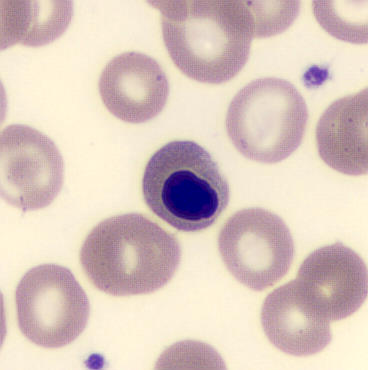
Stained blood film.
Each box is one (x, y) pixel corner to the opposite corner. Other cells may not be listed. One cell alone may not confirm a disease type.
Erythroblast: (140, 137) to (232, 234)